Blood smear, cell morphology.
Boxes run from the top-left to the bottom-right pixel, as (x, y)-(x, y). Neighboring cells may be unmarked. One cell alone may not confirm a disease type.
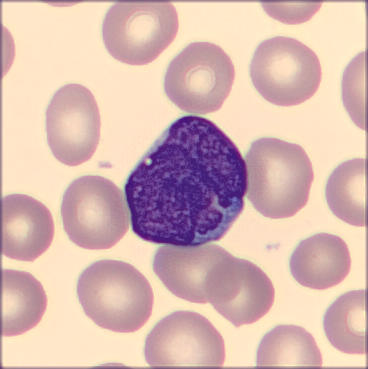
(122, 113)-(249, 247): lymphoblast